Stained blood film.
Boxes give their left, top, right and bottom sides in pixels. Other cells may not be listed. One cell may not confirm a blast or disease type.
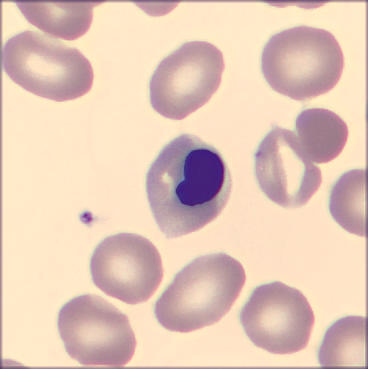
left=145, top=132, right=230, bottom=237: erythroblast